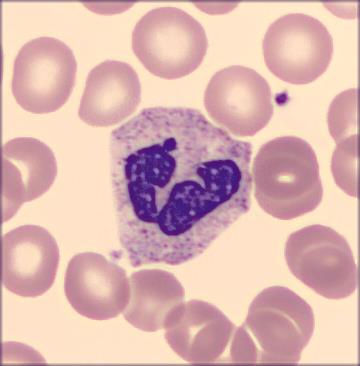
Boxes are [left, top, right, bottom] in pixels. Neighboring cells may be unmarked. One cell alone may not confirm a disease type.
Microscope photo of a blood film.
Neutrophil: [107, 105, 253, 268]